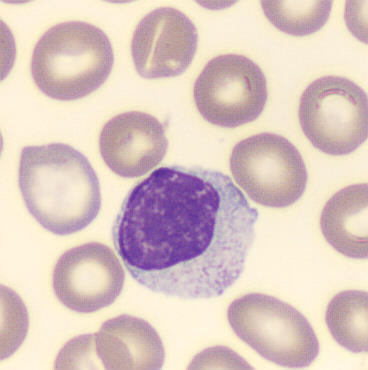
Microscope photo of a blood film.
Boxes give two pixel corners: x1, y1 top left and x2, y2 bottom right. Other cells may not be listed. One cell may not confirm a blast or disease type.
x1=110 y1=160 x2=258 y2=302: large granular lymphocyte